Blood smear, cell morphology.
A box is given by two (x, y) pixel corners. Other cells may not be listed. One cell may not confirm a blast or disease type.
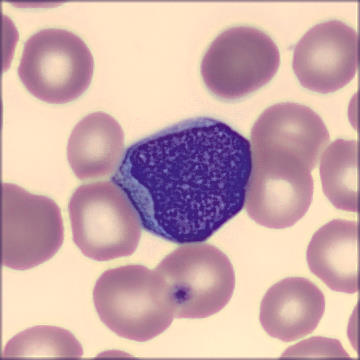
(114, 113)-(255, 244): myeloblast